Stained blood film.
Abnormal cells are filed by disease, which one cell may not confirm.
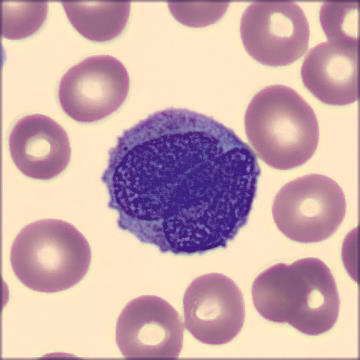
Classified as an acute promyelocytic leukemia (AML-M3) cell.